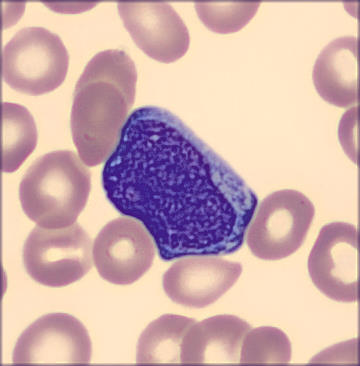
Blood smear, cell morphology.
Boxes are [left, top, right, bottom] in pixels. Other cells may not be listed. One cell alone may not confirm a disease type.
Undifferentiated blast: [99, 104, 256, 263]